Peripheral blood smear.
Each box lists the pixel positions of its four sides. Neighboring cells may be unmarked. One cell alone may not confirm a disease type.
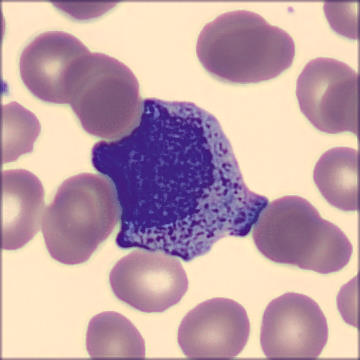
Acute promyelocytic leukemia (AML-M3) cell: left=92, top=97, right=260, bottom=263